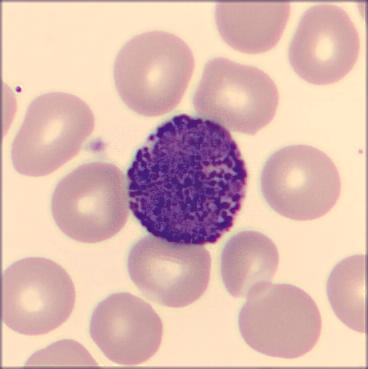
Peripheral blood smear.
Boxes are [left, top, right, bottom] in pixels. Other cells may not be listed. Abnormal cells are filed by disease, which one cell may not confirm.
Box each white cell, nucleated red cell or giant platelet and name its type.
Basophil: [124, 112, 248, 247]